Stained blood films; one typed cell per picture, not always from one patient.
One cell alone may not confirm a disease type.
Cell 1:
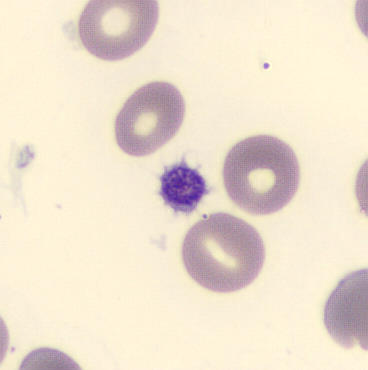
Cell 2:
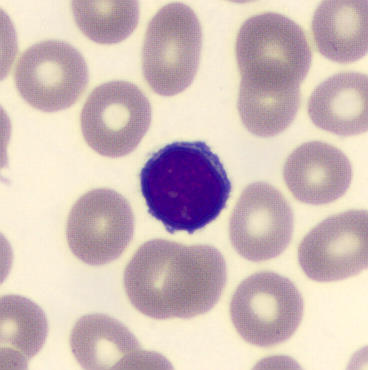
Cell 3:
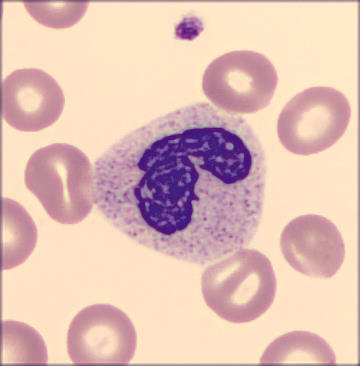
Cell 1: giant platelet
Cell 2: lymphocyte
Cell 3: neutrophil